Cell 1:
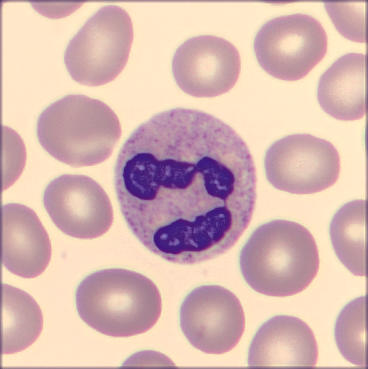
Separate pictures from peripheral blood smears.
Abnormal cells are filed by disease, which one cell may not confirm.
Neutrophil.
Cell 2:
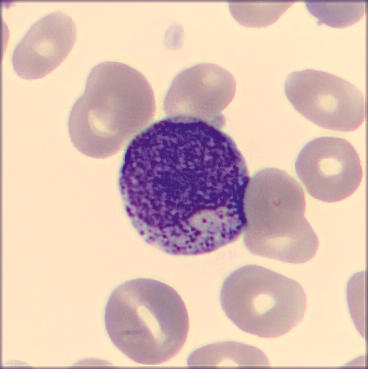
Myelocyte.
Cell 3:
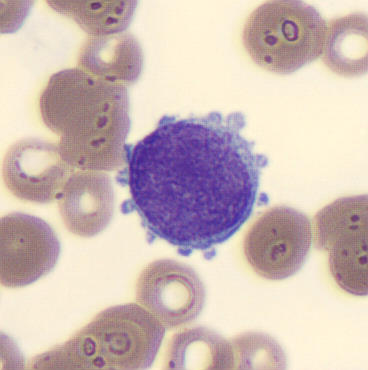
Undifferentiated blast.